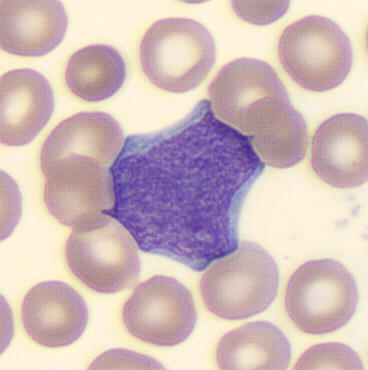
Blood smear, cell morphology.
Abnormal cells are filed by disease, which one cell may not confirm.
Mantle cell lymphoma cell.